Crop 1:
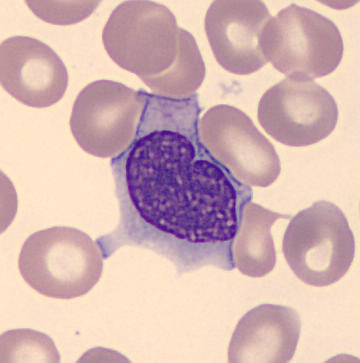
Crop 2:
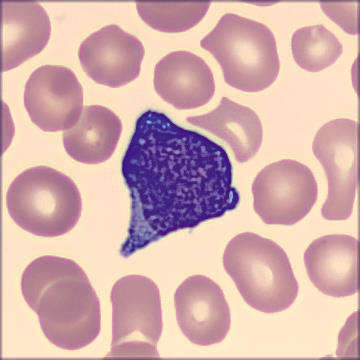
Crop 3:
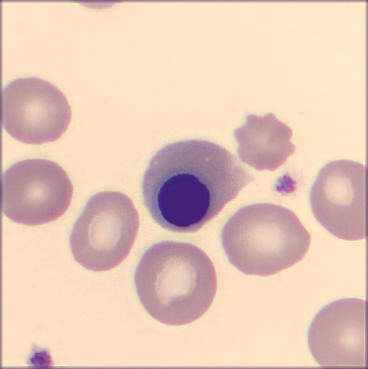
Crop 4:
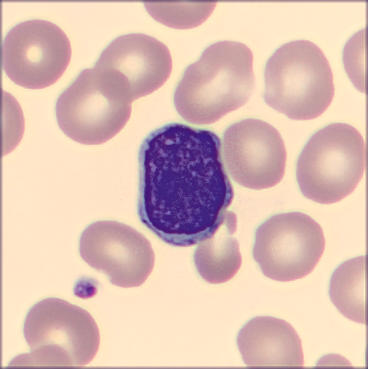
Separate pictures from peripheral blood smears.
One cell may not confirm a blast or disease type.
Crop 1: hyperbasophilic/activated lymphocyte
Crop 2: lymphoblast
Crop 3: erythroblast
Crop 4: chronic lymphocytic leukemia cell